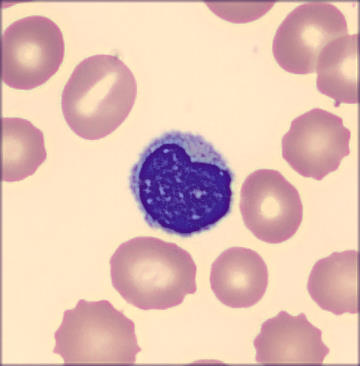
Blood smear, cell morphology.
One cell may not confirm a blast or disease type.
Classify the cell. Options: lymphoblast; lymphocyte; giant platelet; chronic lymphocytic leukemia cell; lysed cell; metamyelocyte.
This is a lymphocyte.